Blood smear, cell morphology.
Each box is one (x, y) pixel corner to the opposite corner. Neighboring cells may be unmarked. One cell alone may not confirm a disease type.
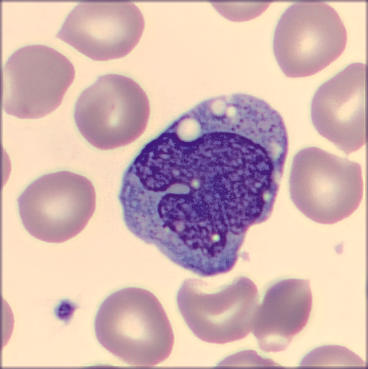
Monocyte: (117, 91) to (289, 278)